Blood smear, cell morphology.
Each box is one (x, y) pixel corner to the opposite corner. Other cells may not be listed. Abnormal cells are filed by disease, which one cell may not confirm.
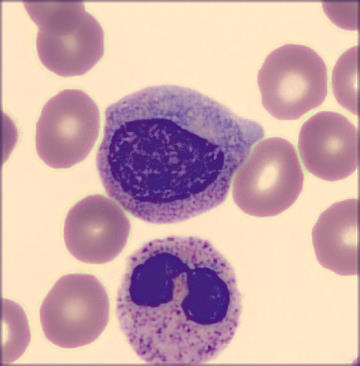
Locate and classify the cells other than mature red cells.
Neutrophil: (81, 233) to (259, 356)
Myelocyte: (94, 83) to (255, 224)